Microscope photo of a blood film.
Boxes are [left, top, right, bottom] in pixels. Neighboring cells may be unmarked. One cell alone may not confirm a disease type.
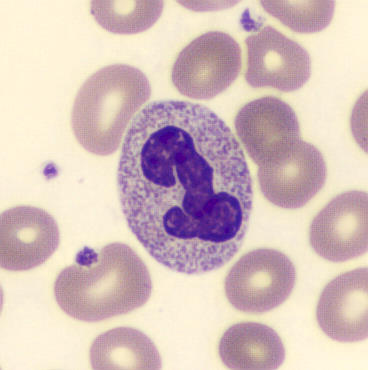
[112, 99, 256, 276]: neutrophil